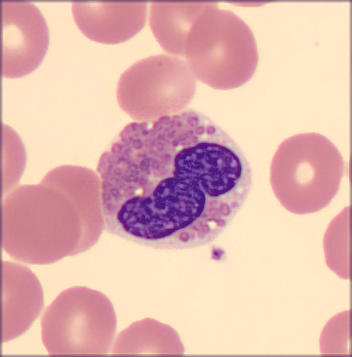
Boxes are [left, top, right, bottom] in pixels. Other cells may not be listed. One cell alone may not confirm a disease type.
Blood smear, cell morphology.
[97, 109, 251, 253]: eosinophil